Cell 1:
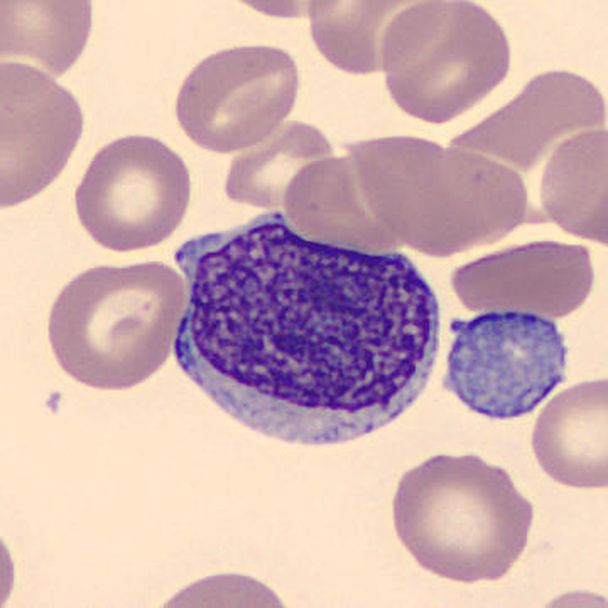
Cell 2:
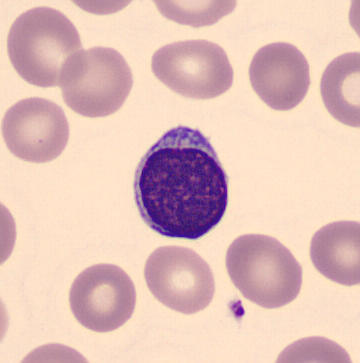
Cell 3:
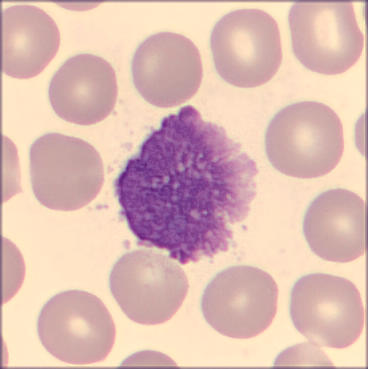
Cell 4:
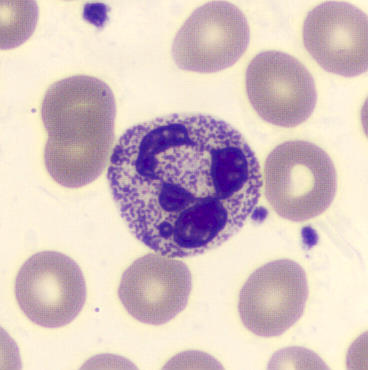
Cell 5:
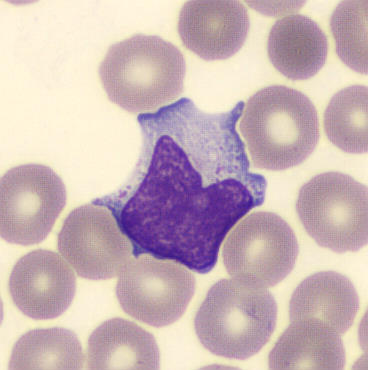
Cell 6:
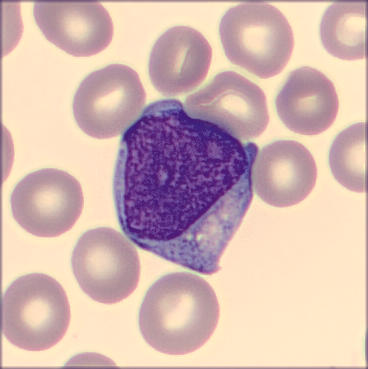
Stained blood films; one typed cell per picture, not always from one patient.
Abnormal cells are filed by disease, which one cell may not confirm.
Cell 1: monoblast
Cell 2: chronic lymphocytic leukemia cell
Cell 3: lysed cell
Cell 4: neutrophil
Cell 5: hyperbasophilic/activated lymphocyte
Cell 6: myeloblast